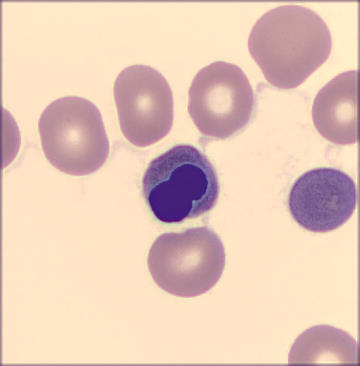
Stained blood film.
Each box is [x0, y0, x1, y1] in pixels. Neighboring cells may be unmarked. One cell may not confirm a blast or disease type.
[140, 143, 221, 223]: erythroblast